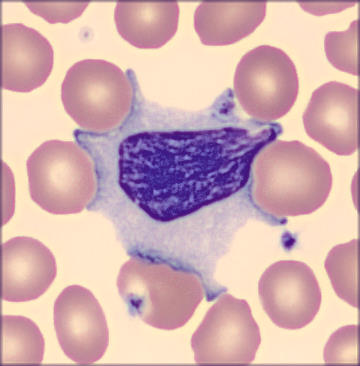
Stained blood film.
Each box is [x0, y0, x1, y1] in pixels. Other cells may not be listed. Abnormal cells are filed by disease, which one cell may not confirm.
[79, 99, 272, 277]: marginal zone lymphoma cell